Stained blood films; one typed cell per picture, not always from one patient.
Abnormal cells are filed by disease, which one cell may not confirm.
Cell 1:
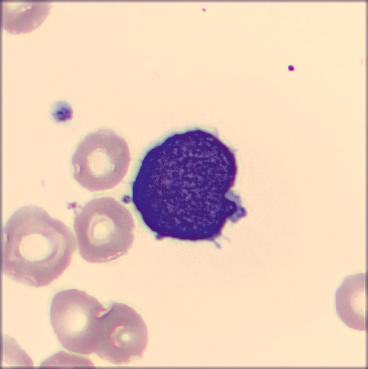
Lymphoblast.
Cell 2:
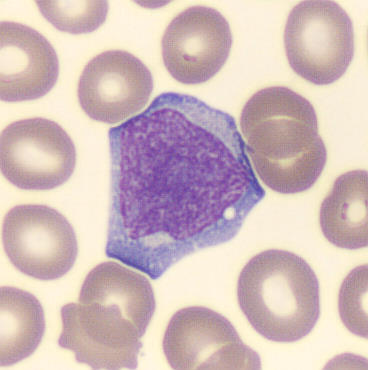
Undifferentiated blast.
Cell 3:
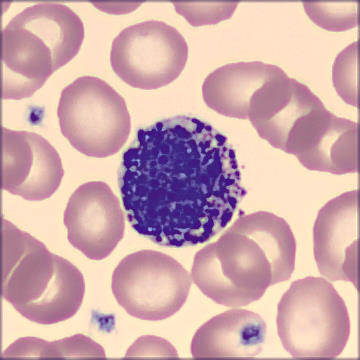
Basophil.
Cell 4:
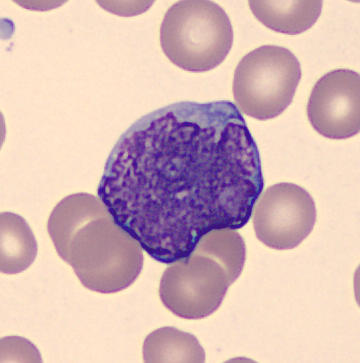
Lymphoblast.
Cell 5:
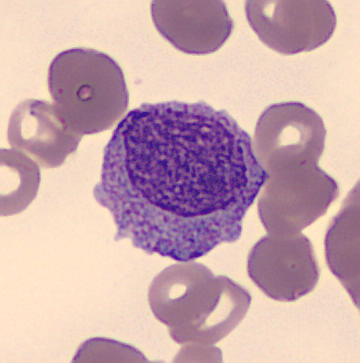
Acute promyelocytic leukemia (AML-M3) cell.
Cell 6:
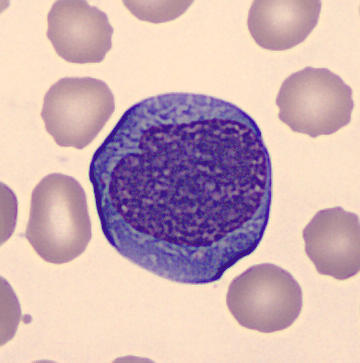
Hyperbasophilic/activated lymphocyte.